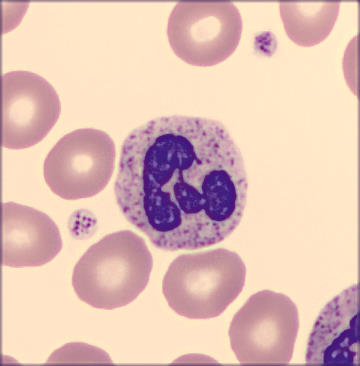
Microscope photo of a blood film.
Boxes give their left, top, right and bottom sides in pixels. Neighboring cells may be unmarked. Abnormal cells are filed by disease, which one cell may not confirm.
left=114, top=113, right=249, bottom=254: neutrophil